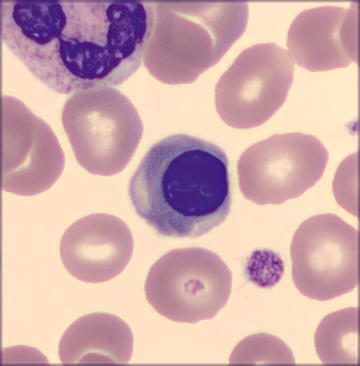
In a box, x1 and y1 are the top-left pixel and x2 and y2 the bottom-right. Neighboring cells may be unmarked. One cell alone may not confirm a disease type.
Blood smear, cell morphology.
Neutrophil: x1=0 y1=0 x2=152 y2=94
Erythroblast: x1=129 y1=133 x2=232 y2=238